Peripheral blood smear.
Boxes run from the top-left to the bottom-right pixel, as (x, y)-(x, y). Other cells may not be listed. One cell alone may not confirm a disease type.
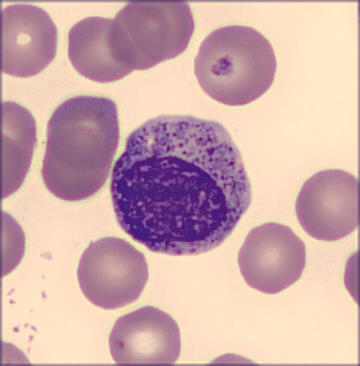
(107, 114)-(253, 259): myelocyte